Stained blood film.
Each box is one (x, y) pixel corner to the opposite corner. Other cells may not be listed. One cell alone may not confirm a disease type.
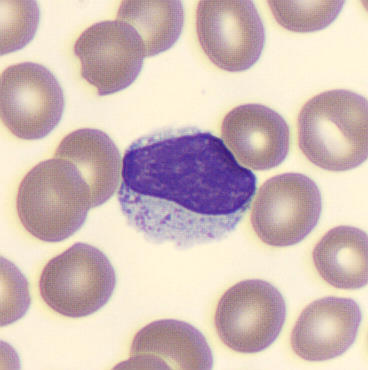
(116, 122) to (259, 251): large granular lymphocyte